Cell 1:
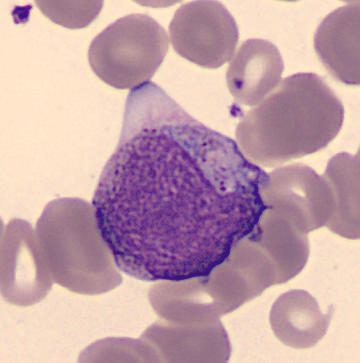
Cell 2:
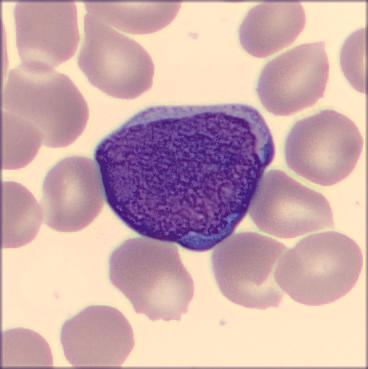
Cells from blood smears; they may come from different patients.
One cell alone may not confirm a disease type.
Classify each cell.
Cell 1: myelocyte
Cell 2: myeloblast